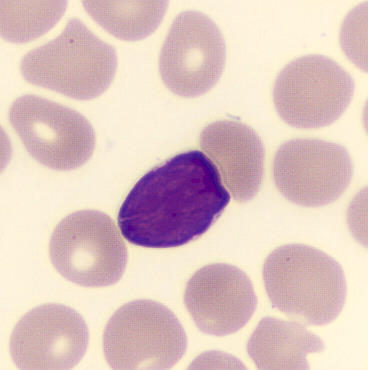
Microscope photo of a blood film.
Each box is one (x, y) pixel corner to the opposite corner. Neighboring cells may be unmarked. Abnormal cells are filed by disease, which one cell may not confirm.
(116, 145) to (228, 251): follicular lymphoma cell